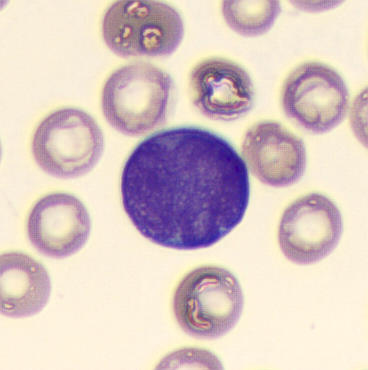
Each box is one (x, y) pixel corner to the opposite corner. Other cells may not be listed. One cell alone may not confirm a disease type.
Microscope photo of a blood film.
Acute promyelocytic leukemia (AML-M3) cell: (116, 120) to (256, 256)